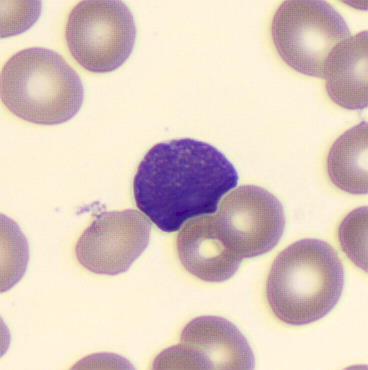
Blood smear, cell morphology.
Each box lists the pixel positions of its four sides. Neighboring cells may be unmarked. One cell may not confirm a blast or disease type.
Lymphoblast: left=130, top=134, right=240, bottom=232